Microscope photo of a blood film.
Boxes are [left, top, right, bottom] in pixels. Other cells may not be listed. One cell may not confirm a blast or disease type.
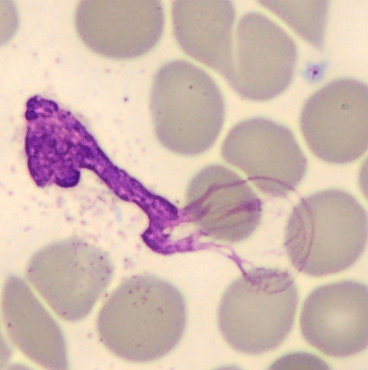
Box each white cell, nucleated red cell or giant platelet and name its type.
Lysed cell: [15, 77, 180, 249]